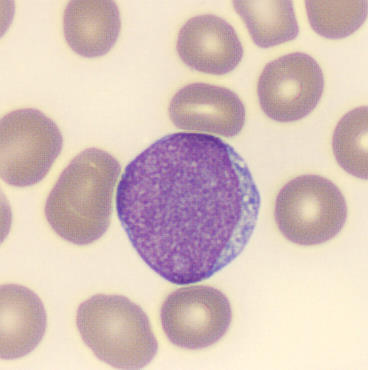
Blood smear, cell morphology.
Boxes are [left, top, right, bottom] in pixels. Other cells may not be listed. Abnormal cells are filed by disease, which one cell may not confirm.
[112, 130, 263, 287]: undifferentiated blast